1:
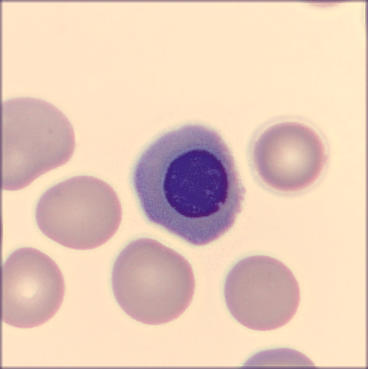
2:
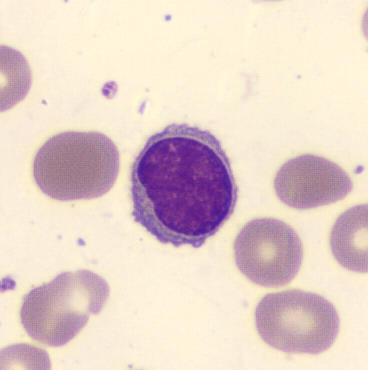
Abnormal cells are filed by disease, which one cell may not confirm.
Separate pictures from peripheral blood smears.
1: erythroblast
2: lymphocyte